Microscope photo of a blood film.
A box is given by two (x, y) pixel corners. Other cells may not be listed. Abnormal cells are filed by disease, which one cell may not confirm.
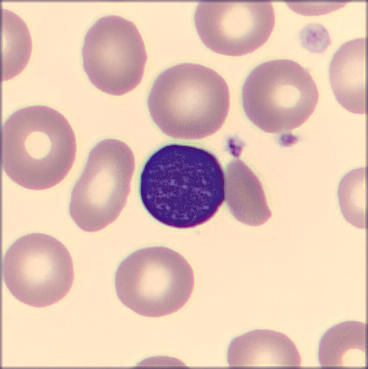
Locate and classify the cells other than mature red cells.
Follicular lymphoma cell: (136, 141)-(225, 230)